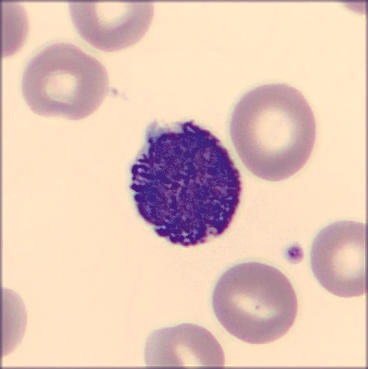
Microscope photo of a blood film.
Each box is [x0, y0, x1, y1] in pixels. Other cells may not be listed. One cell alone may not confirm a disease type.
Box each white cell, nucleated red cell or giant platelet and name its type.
Basophil: [127, 118, 242, 247]